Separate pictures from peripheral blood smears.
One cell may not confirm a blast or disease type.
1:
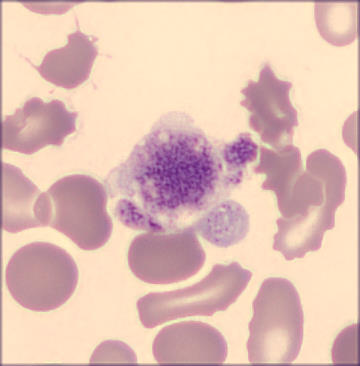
Giant platelet.
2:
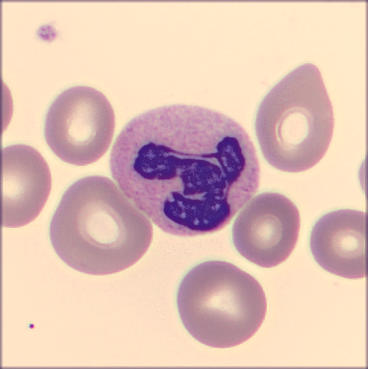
Neutrophil.
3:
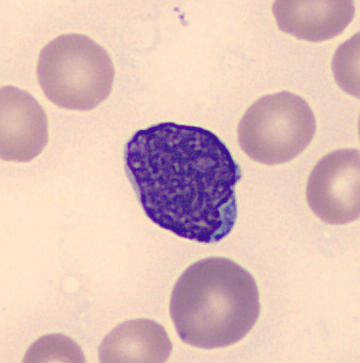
Lymphoblast.